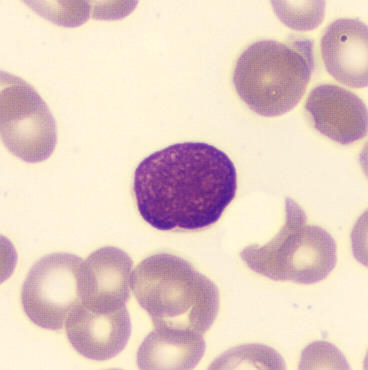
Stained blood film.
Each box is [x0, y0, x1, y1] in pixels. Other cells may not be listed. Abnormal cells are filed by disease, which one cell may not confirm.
[129, 137, 240, 234]: lymphoblast